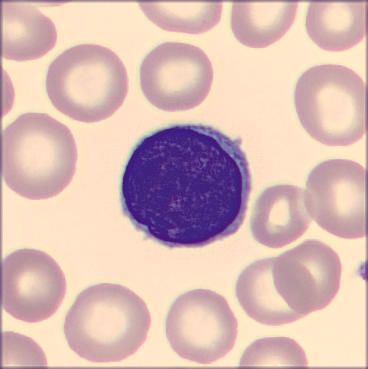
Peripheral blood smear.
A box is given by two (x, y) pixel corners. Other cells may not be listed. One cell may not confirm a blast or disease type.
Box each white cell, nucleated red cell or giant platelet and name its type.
Sézary cell: (118, 121)-(254, 250)